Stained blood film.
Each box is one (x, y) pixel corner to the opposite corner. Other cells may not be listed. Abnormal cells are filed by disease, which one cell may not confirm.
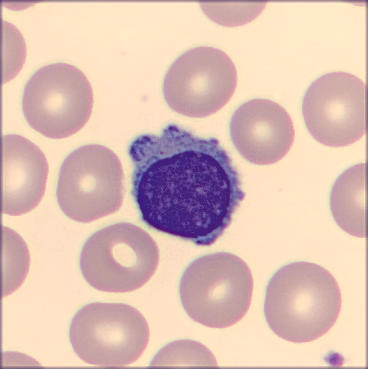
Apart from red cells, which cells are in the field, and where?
Lymphocyte: (128, 122) to (243, 245)